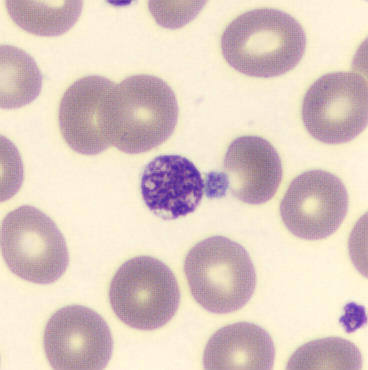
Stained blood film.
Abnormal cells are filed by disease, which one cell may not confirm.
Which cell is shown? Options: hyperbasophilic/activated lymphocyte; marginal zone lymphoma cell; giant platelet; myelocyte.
The cell is a giant platelet.